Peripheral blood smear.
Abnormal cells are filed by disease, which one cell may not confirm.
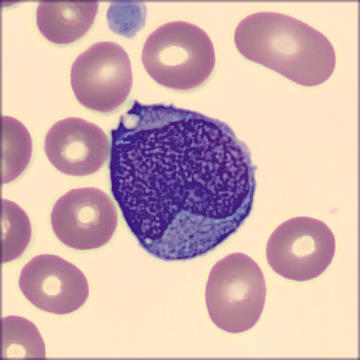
The cell is an acute promyelocytic leukemia (AML-M3) cell.